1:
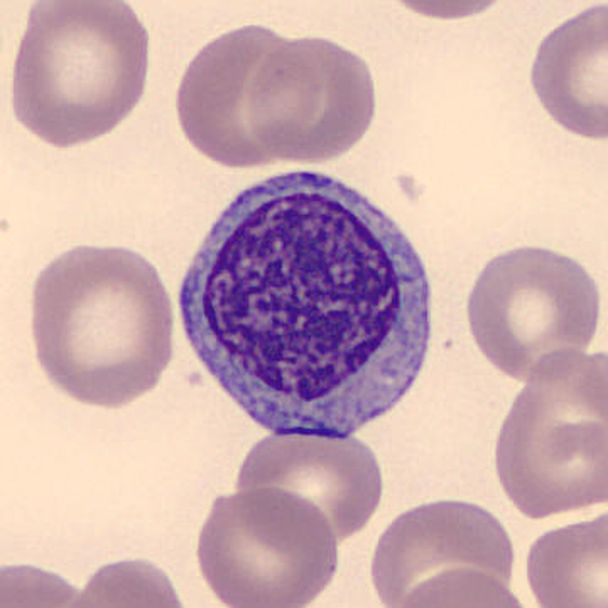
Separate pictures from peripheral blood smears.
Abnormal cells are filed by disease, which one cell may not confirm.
Monoblast.
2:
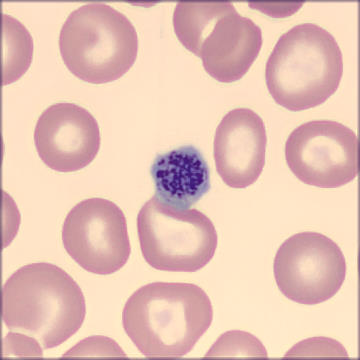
Giant platelet.
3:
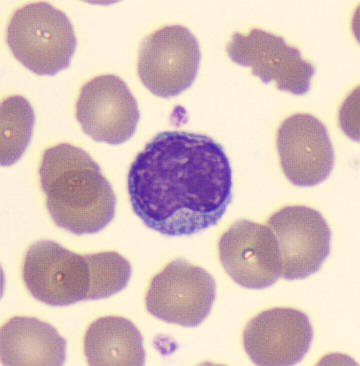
Lymphocyte.
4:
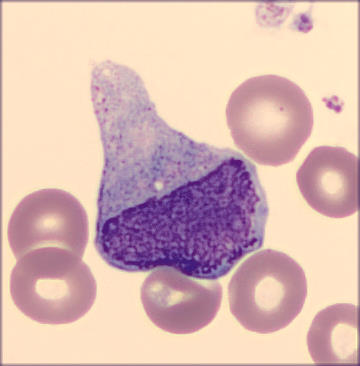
Monocyte.